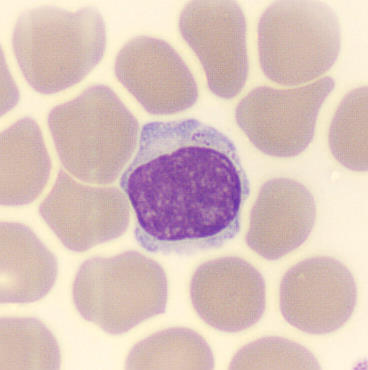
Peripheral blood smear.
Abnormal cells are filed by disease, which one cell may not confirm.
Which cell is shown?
Large granular lymphocyte.